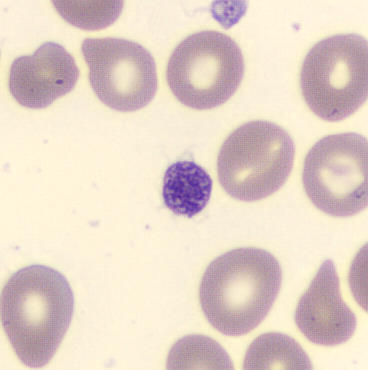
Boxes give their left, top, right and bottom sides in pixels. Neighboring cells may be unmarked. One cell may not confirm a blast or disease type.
Stained blood film.
Giant platelet: left=148, top=147, right=228, bottom=222